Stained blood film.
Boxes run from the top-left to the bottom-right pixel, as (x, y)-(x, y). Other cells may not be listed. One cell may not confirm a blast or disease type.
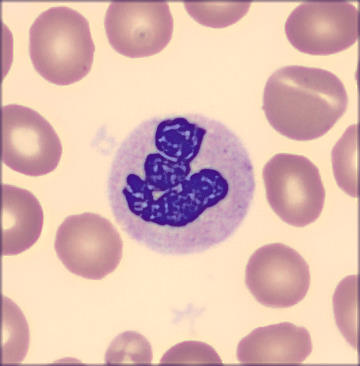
Neutrophil: (105, 112)-(256, 259)